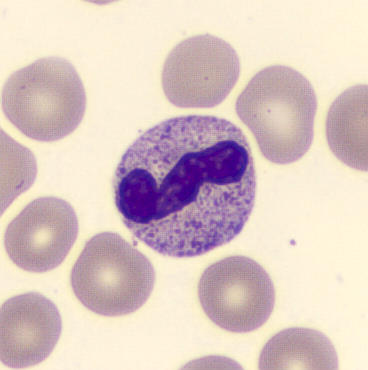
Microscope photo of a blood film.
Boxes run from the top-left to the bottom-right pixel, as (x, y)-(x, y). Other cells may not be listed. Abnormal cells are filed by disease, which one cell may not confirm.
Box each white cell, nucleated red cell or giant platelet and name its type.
Neutrophil: (111, 112)-(260, 262)